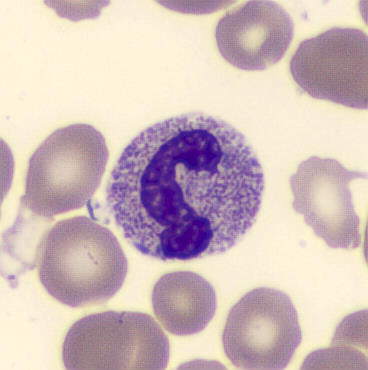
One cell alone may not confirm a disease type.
Blood smear, cell morphology.
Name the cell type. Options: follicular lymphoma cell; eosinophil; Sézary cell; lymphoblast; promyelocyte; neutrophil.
The cell is a neutrophil.